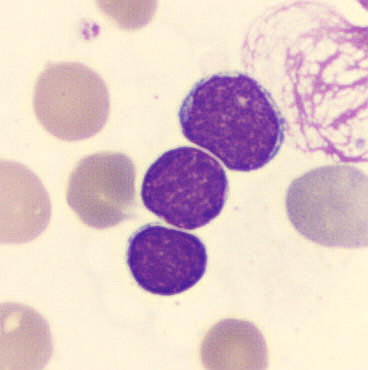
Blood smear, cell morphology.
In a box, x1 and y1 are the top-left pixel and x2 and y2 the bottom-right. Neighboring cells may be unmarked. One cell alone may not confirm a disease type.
Follicular lymphoma cell: x1=121 y1=223 x2=211 y2=296
Follicular lymphoma cell: x1=139 y1=145 x2=229 y2=230
Follicular lymphoma cell: x1=177 y1=68 x2=287 y2=173
3 cells are marked: follicular lymphoma cell (3).